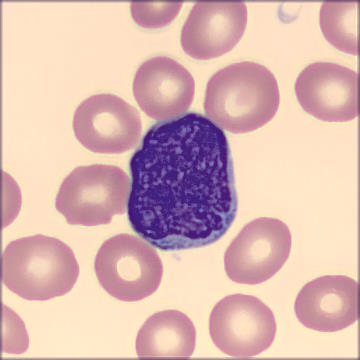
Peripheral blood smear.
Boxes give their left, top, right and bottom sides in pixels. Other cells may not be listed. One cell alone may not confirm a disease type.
Undifferentiated blast: left=125, top=112, right=240, bottom=254